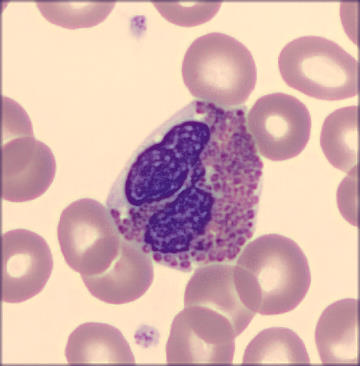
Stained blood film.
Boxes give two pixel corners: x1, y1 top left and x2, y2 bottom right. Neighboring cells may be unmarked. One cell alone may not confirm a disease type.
Eosinophil: x1=105 y1=99 x2=265 y2=272